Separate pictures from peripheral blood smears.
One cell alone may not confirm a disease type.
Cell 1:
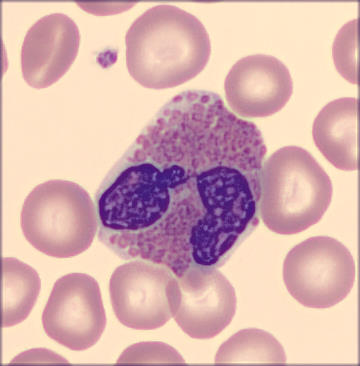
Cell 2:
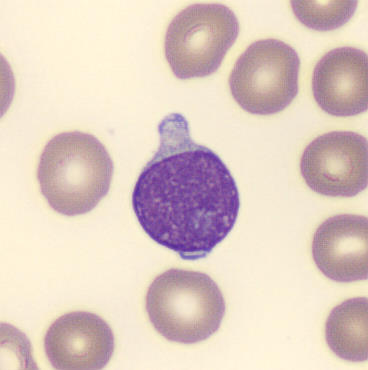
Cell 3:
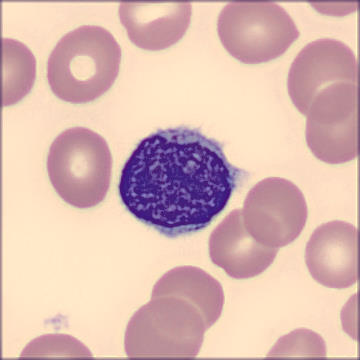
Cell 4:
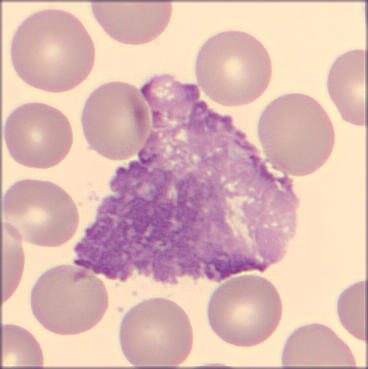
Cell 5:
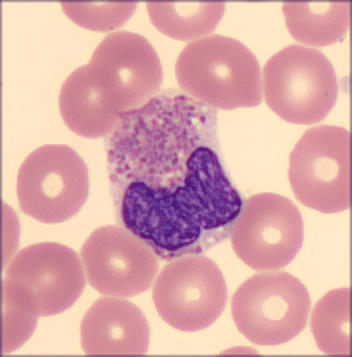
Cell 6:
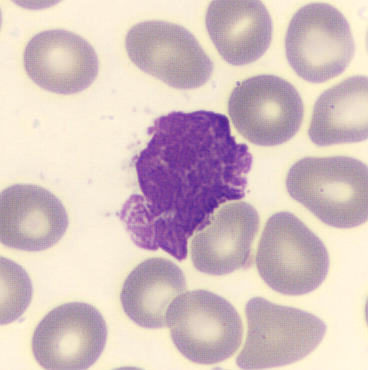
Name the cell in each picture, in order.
Cell 1: eosinophil
Cell 2: undifferentiated blast
Cell 3: mantle cell lymphoma cell
Cell 4: lysed cell
Cell 5: eosinophil
Cell 6: lysed cell